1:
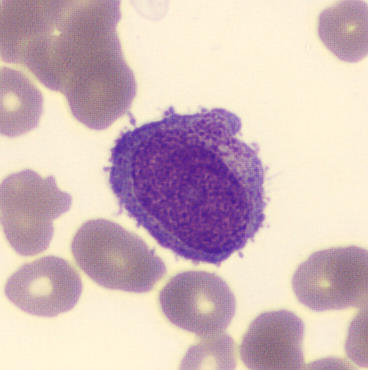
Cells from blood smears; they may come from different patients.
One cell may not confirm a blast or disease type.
Acute promyelocytic leukemia (AML-M3) cell.
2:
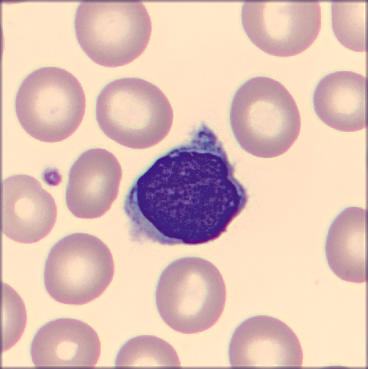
Sézary cell.